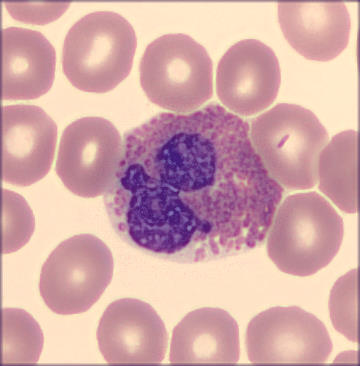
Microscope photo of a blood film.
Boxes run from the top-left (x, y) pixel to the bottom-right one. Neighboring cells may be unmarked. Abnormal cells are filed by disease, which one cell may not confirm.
(105, 102) to (280, 266): eosinophil